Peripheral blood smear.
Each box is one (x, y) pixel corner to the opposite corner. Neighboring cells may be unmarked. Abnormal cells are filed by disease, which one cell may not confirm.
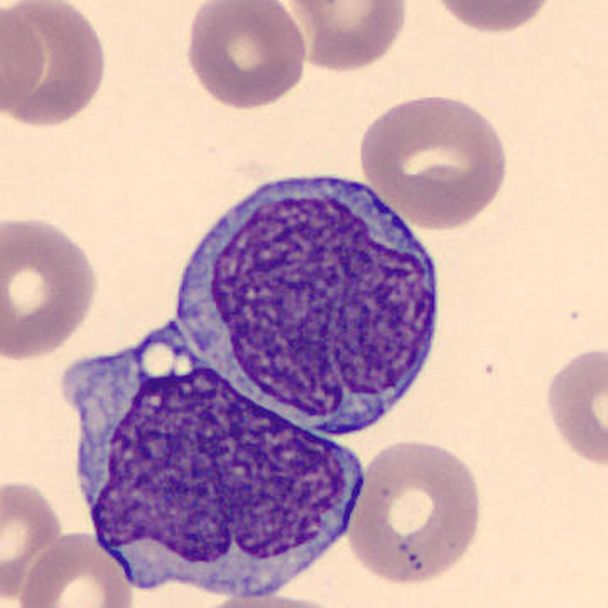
(65, 322) to (360, 600): monoblast
(179, 176) to (439, 436): monoblast